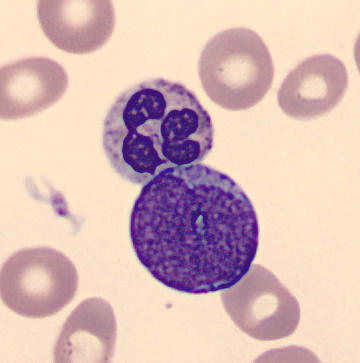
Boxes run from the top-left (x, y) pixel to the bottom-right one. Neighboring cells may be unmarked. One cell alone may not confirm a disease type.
Blood smear, cell morphology.
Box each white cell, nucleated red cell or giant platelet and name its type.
Neutrophil: (101, 75) to (214, 187)
Myeloblast: (126, 161) to (259, 295)